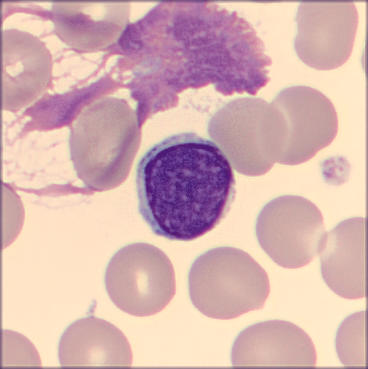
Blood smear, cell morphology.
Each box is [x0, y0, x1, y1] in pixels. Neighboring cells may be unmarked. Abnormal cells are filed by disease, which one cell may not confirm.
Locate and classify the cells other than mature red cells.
Chronic lymphocytic leukemia cell: [134, 132, 235, 240]